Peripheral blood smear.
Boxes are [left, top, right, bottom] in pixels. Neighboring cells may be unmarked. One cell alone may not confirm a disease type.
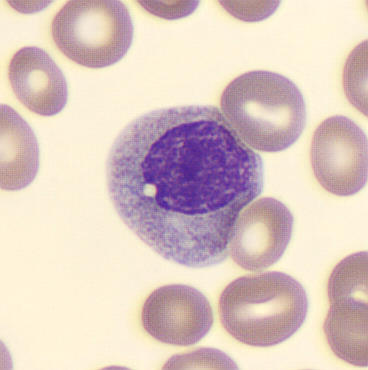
Myelocyte: [104, 102, 266, 269]